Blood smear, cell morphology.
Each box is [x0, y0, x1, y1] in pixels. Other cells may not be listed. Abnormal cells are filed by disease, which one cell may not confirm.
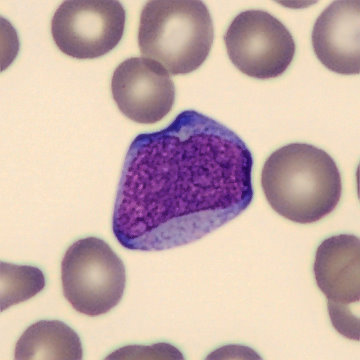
[109, 107, 257, 254]: myeloblast